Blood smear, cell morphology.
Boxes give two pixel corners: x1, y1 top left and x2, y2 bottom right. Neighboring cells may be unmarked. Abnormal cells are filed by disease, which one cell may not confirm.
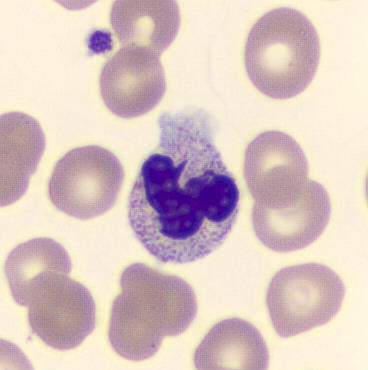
Neutrophil: x1=125 y1=108 x2=243 y2=266